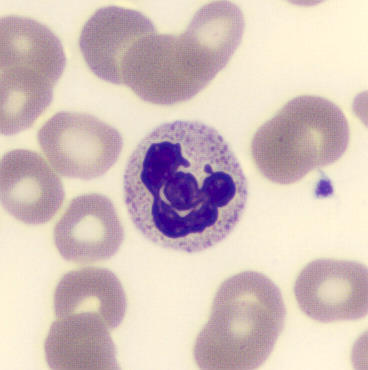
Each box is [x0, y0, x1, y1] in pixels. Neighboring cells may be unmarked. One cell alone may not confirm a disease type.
Stained blood film.
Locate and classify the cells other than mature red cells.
Neutrophil: [122, 117, 250, 255]